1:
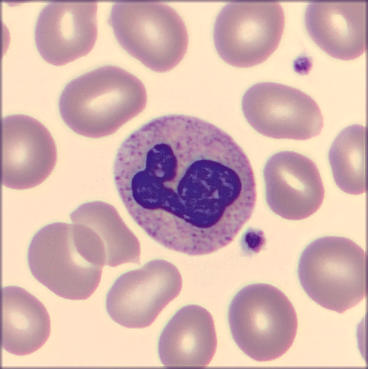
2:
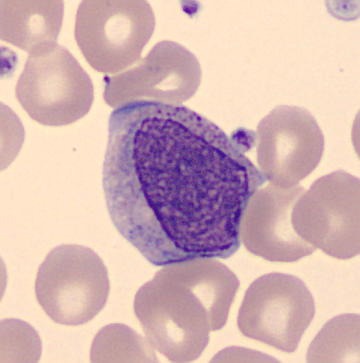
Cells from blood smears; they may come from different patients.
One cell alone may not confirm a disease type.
1: neutrophil
2: myelocyte